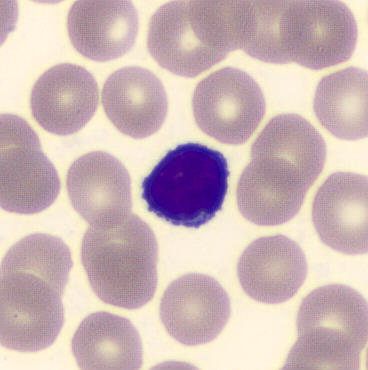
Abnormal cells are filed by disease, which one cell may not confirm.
Blood smear, cell morphology.
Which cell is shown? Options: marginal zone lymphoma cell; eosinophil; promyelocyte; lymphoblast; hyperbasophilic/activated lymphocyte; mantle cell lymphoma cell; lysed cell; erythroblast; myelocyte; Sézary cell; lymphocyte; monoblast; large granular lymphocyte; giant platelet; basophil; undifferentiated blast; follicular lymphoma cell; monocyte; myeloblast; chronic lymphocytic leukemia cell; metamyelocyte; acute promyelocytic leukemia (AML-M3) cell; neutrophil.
The cell is a lymphocyte.